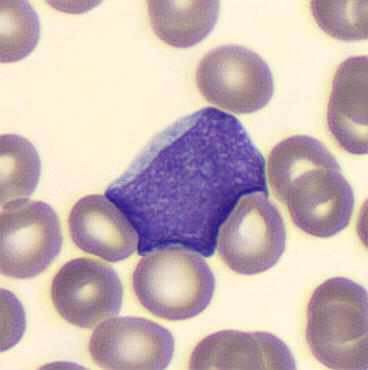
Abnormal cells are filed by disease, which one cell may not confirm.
Blood smear, cell morphology.
Cell type: myeloblast.